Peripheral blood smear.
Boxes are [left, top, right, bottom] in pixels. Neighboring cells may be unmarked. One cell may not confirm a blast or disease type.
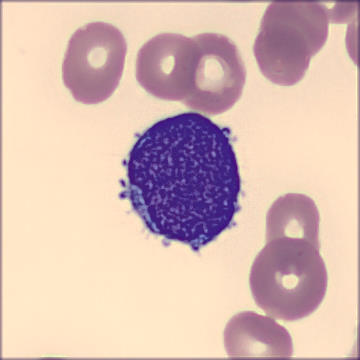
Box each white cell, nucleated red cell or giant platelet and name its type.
Undifferentiated blast: [123, 111, 244, 252]